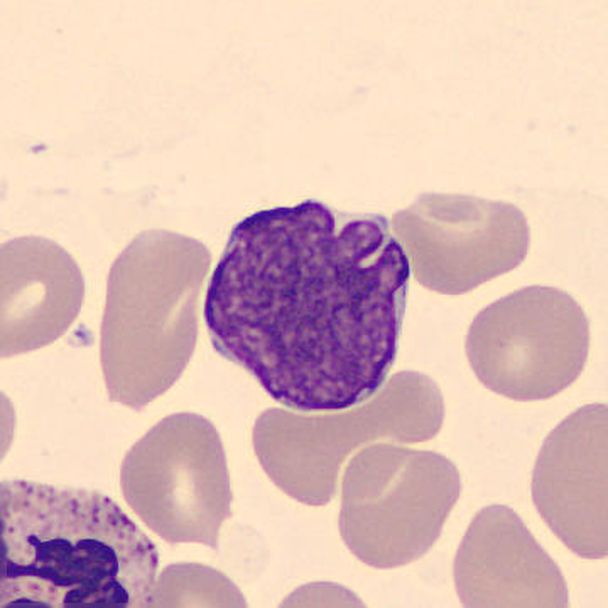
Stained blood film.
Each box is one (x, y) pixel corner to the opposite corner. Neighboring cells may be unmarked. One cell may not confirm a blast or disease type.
Follicular lymphoma cell: (200, 195) to (414, 412)